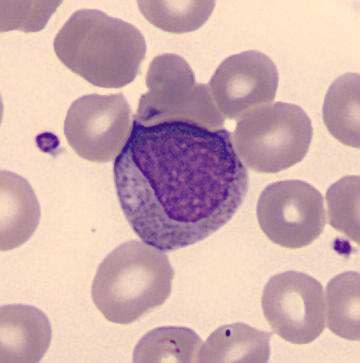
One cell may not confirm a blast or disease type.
Blood smear, cell morphology.
Classified as a myelocyte.